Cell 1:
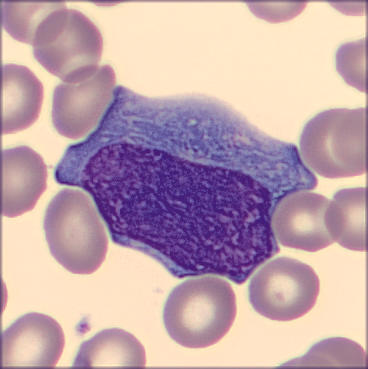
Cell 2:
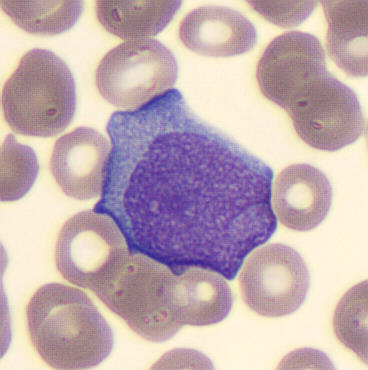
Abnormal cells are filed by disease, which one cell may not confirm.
Separate pictures from peripheral blood smears.
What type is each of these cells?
Cell 1: hyperbasophilic/activated lymphocyte
Cell 2: myeloblast